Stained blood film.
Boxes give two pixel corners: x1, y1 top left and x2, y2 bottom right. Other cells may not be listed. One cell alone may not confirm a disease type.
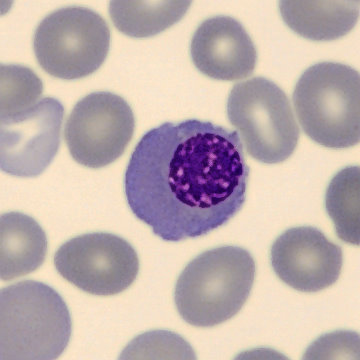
x1=122 y1=114 x2=252 y2=244: erythroblast